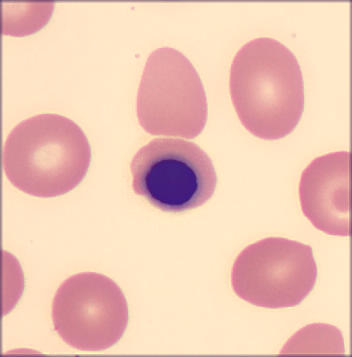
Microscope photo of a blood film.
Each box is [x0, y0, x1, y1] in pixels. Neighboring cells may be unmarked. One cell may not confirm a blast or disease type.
[128, 137, 218, 213]: erythroblast